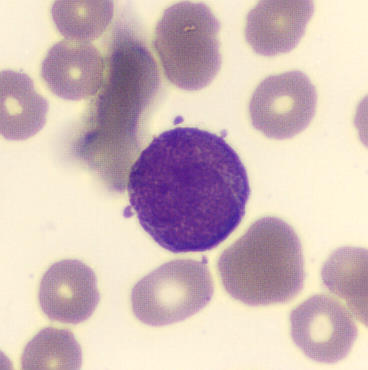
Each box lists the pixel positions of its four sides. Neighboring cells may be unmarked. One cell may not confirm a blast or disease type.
Blood smear, cell morphology.
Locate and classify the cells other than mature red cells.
Acute promyelocytic leukemia (AML-M3) cell: left=127, top=124, right=253, bottom=255